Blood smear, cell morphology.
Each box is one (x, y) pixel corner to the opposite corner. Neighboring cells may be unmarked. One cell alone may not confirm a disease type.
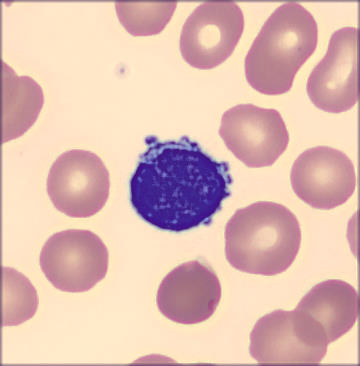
(126, 133) to (233, 234): lymphocyte